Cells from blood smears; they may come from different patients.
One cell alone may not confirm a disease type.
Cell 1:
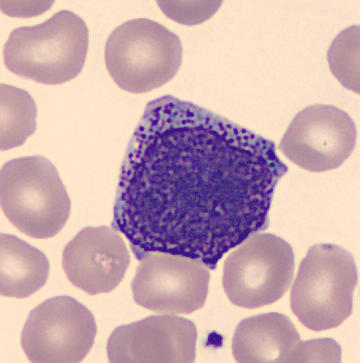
Promyelocyte.
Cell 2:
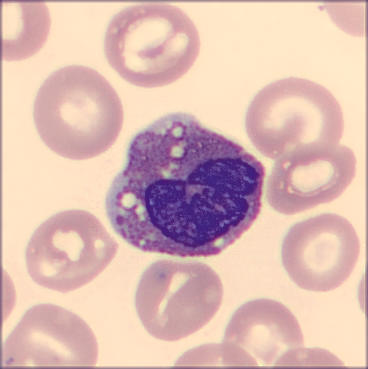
Eosinophil.
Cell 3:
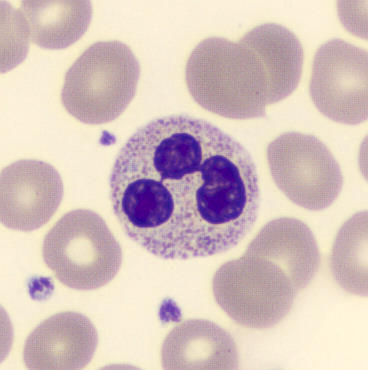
Neutrophil.
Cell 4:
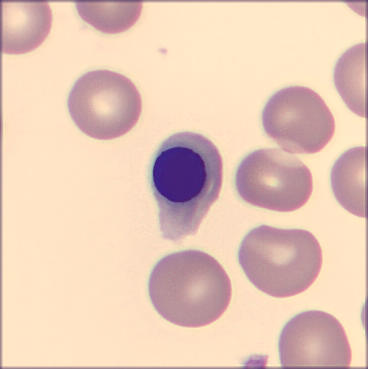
Erythroblast.
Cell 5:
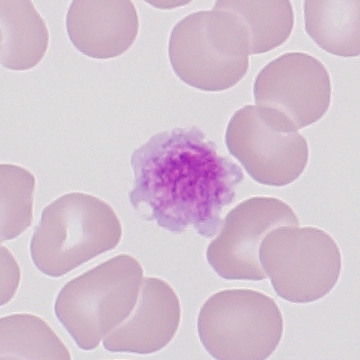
Giant platelet.
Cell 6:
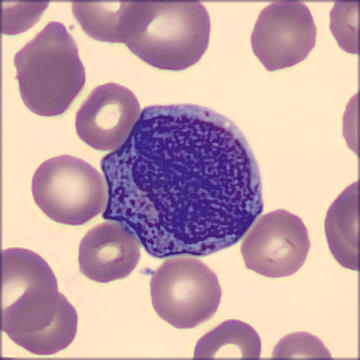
Acute promyelocytic leukemia (AML-M3) cell.
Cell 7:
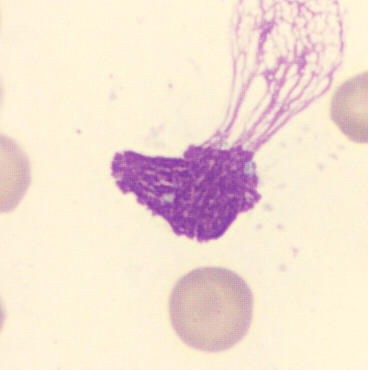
Lysed cell.
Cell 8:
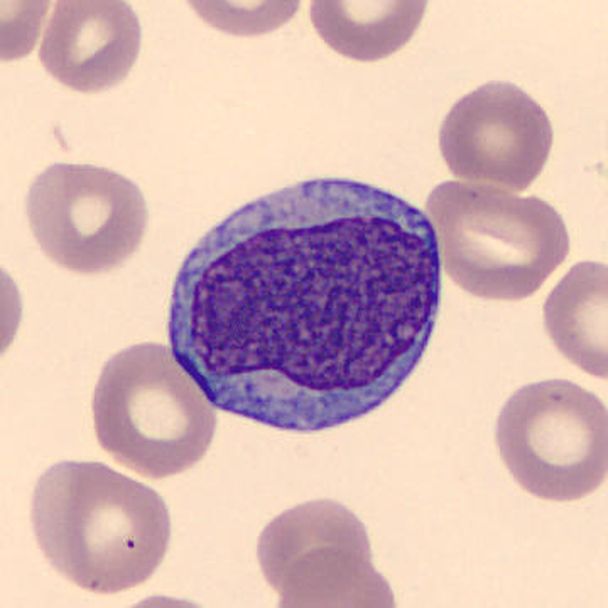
Monoblast.